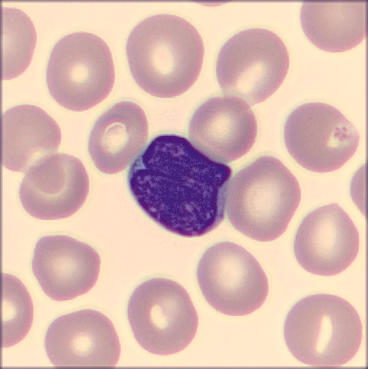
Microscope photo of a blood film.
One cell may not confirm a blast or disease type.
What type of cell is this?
This is a chronic lymphocytic leukemia cell.